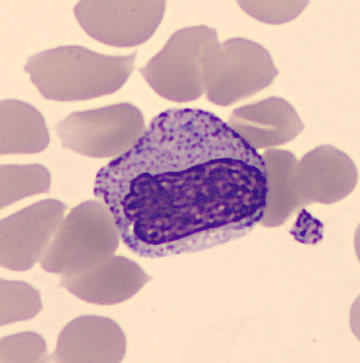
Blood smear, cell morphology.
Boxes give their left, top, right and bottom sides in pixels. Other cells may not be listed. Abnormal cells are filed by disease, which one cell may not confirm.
Myelocyte: left=95, top=104, right=269, bottom=257